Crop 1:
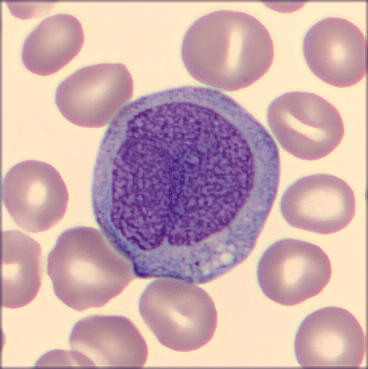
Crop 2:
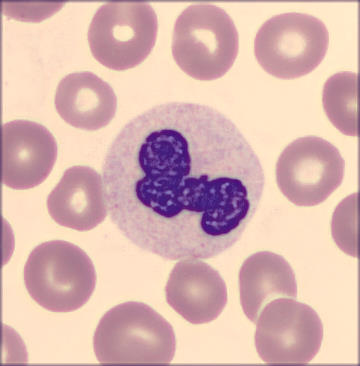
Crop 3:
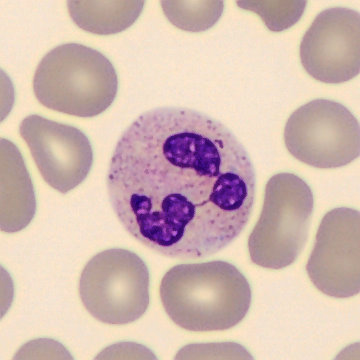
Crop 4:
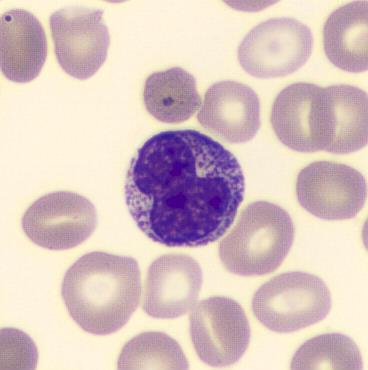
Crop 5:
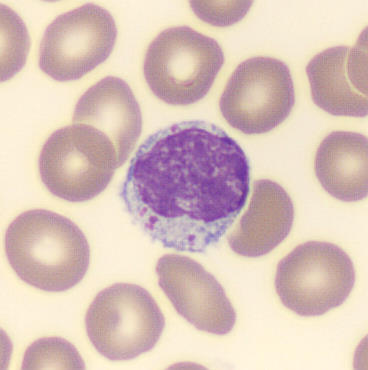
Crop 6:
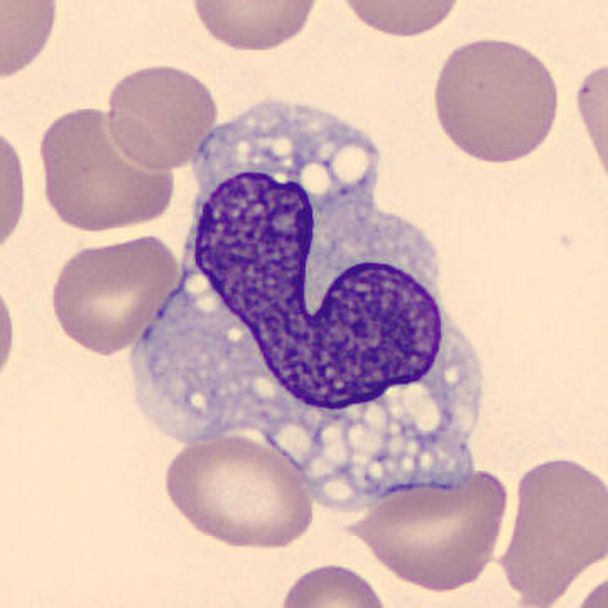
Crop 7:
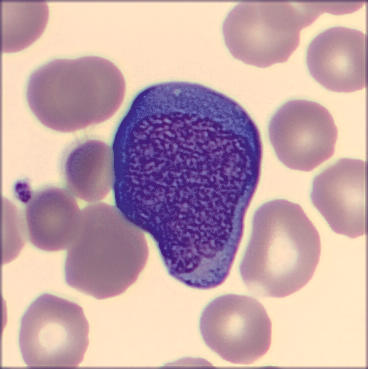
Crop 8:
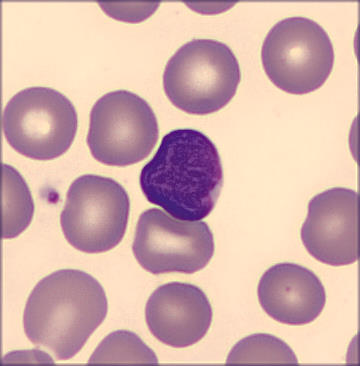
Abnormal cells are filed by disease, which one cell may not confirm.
Stained blood films; one typed cell per picture, not always from one patient.
Crop 1: monoblast
Crop 2: neutrophil
Crop 3: neutrophil
Crop 4: metamyelocyte
Crop 5: large granular lymphocyte
Crop 6: monocyte
Crop 7: myeloblast
Crop 8: follicular lymphoma cell